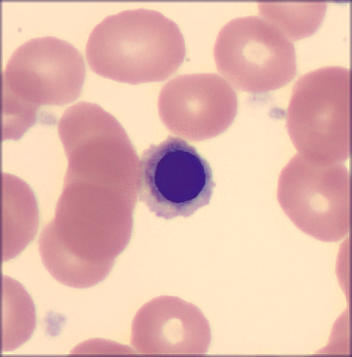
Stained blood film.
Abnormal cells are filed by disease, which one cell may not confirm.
Erythroblast.